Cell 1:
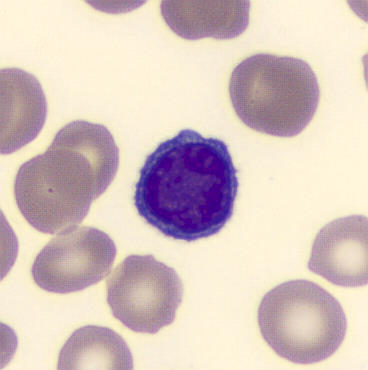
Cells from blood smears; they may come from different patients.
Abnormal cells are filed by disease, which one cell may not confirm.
Lymphocyte.
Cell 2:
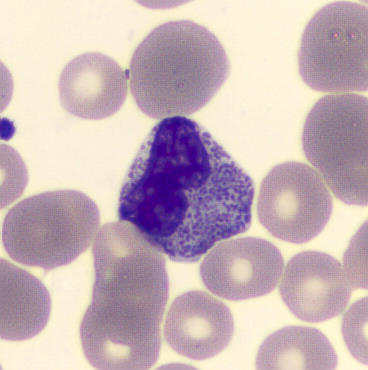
Metamyelocyte.
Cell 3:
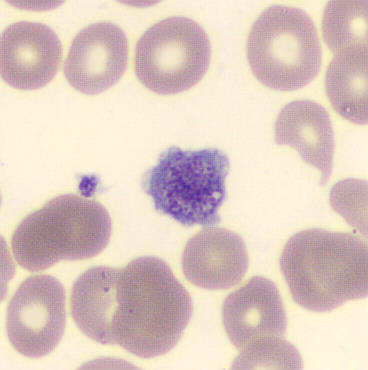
Giant platelet.
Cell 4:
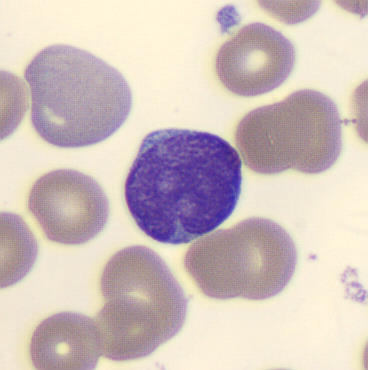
Undifferentiated blast.